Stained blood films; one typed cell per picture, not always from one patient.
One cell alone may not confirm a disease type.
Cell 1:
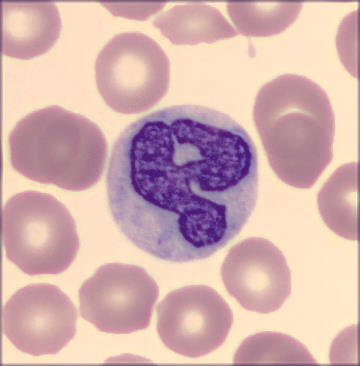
Monocyte.
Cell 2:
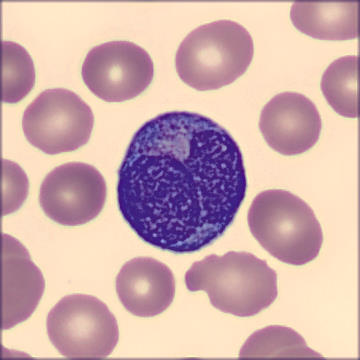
Acute promyelocytic leukemia (AML-M3) cell.